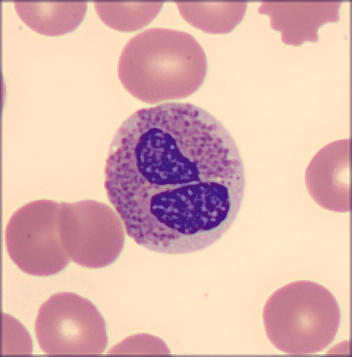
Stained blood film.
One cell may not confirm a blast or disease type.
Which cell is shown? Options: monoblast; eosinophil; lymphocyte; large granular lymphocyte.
Eosinophil.